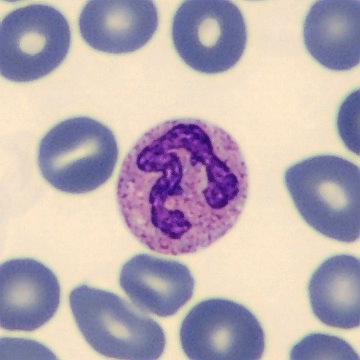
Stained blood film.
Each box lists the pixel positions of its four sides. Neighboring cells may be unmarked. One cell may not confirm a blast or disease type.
left=114, top=115, right=252, bottom=259: neutrophil